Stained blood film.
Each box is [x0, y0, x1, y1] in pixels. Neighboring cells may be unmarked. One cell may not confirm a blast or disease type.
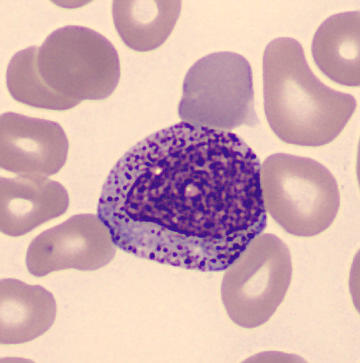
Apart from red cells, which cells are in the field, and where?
Myelocyte: [96, 118, 268, 273]